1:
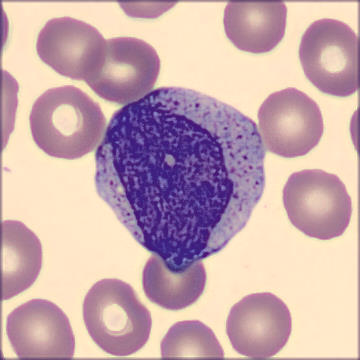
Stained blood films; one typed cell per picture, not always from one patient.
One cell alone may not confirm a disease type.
Acute promyelocytic leukemia (AML-M3) cell.
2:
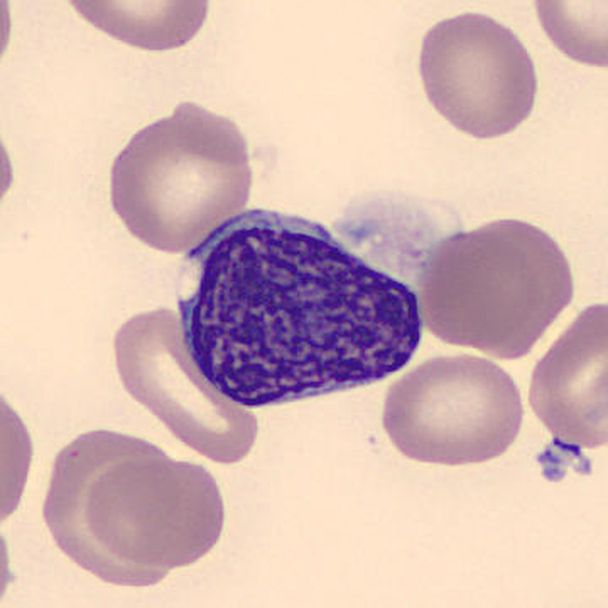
Undifferentiated blast.